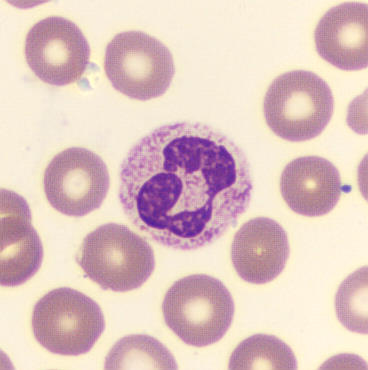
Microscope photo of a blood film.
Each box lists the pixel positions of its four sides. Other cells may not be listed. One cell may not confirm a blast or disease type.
Neutrophil: left=117, top=116, right=255, bottom=253